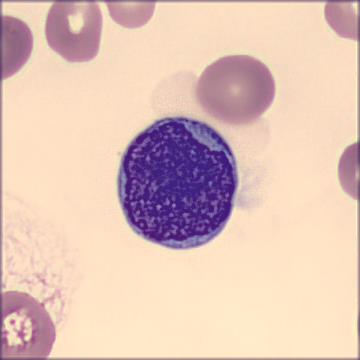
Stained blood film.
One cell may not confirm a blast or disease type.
This is an undifferentiated blast.